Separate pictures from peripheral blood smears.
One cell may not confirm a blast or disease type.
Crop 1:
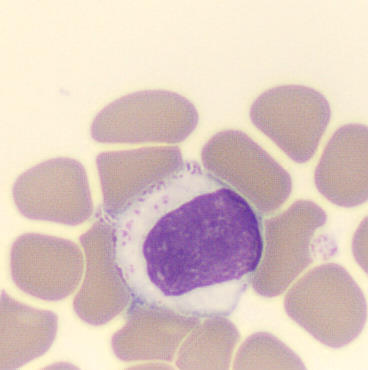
Large granular lymphocyte.
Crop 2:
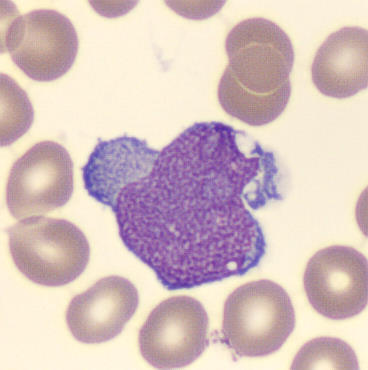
Undifferentiated blast.
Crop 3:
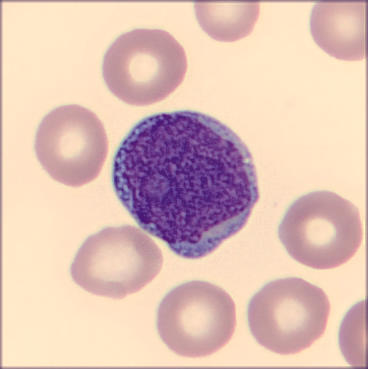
Myeloblast.